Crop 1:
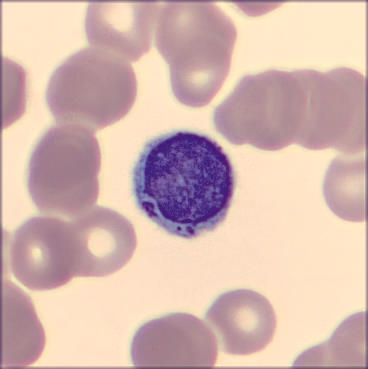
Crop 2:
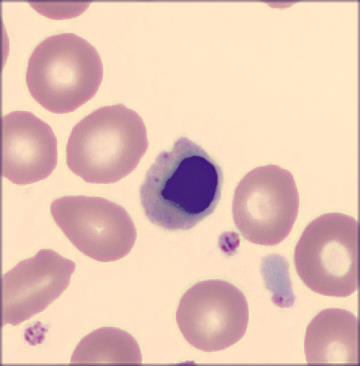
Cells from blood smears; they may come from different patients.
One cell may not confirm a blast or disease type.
Crop 1: large granular lymphocyte
Crop 2: erythroblast